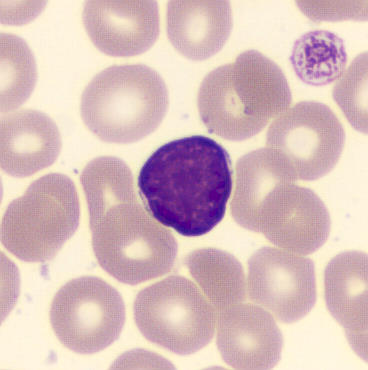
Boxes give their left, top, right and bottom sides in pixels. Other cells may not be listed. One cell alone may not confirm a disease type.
Stained blood film.
left=137, top=134, right=233, bottom=237: follicular lymphoma cell